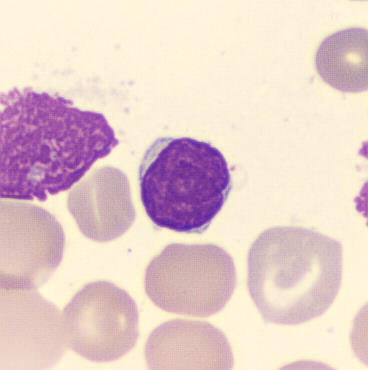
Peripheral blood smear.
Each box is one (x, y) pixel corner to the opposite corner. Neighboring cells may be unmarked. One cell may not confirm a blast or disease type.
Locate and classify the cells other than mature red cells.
Lysed cell: (5, 82) to (124, 191)
Follicular lymphoma cell: (137, 134) to (232, 236)